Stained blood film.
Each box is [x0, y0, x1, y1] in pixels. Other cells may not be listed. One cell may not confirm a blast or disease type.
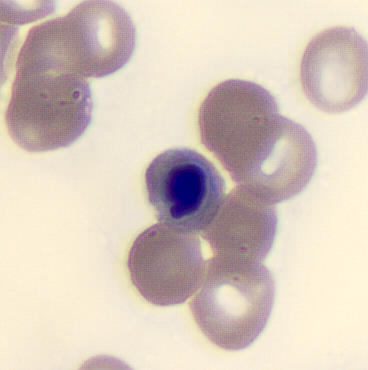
[141, 145, 225, 235]: erythroblast